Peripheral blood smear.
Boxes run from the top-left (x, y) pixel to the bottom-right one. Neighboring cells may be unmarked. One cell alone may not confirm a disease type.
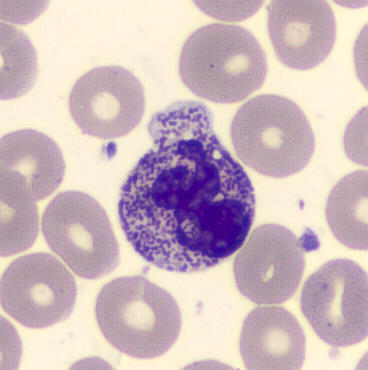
(114, 102) to (258, 275): neutrophil